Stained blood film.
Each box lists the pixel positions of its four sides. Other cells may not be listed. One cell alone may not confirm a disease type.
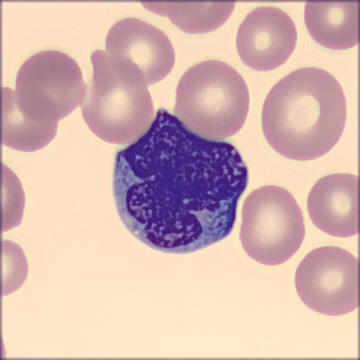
Undifferentiated blast: left=110, top=110, right=249, bottom=256